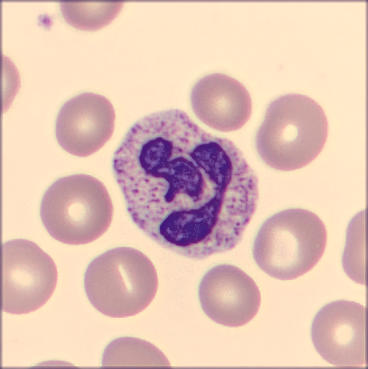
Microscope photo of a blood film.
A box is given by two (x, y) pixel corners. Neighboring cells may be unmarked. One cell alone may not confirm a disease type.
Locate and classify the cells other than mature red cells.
Neutrophil: (111, 106)-(257, 259)